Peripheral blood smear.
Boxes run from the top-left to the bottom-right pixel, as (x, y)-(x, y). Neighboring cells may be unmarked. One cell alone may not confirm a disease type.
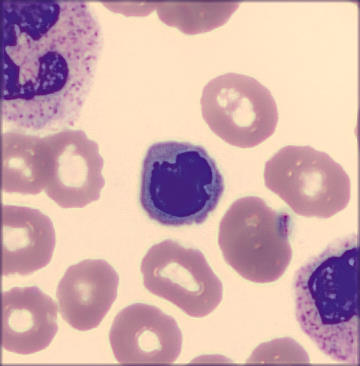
(0, 0)-(102, 132): neutrophil
(136, 138)-(227, 227): erythroblast